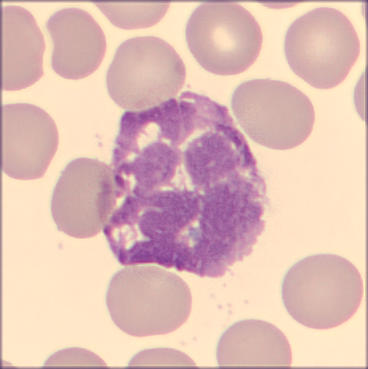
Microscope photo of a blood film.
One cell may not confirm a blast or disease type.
The cell is a lysed cell.